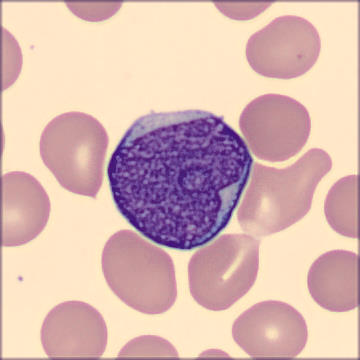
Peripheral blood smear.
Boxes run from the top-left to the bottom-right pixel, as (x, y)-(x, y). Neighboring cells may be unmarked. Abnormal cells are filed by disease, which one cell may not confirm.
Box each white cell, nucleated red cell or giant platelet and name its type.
Undifferentiated blast: (105, 104)-(253, 251)